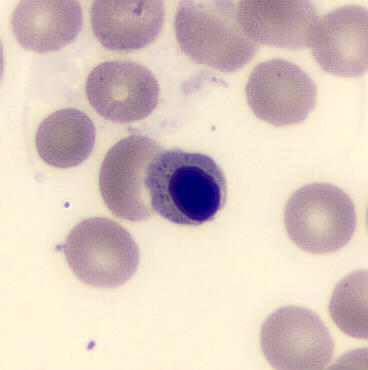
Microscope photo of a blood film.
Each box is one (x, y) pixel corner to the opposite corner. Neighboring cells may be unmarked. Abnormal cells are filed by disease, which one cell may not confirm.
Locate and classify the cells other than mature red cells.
Erythroblast: (143, 146) to (231, 227)